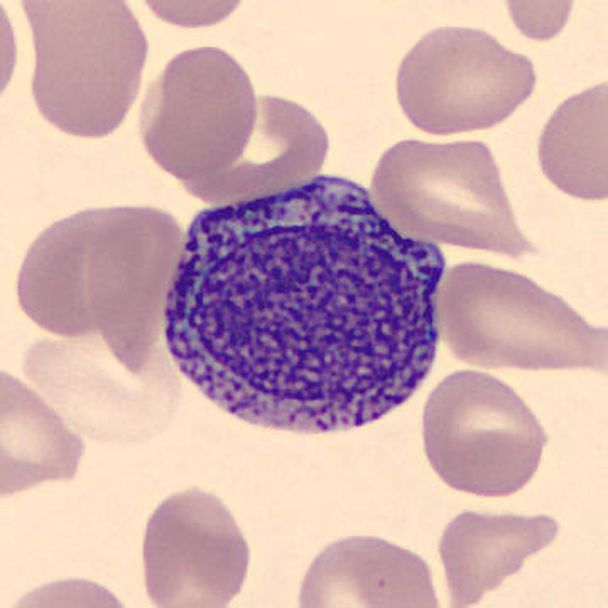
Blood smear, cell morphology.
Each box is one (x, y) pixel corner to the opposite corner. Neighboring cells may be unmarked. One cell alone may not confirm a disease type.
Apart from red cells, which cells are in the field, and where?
Promyelocyte: (162, 174) to (442, 439)